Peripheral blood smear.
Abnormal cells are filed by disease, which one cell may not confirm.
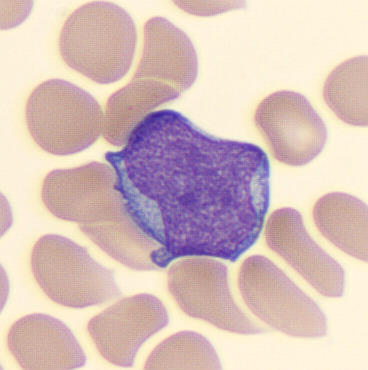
The cell is a myeloblast.